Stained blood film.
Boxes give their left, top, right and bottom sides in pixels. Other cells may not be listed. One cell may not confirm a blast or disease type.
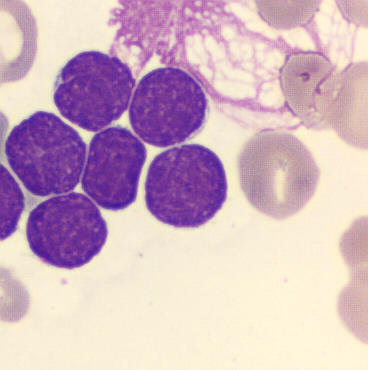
4 cells are marked: follicular lymphoma cell (4).
Follicular lymphoma cell: left=1, top=187, right=112, bottom=267
Follicular lymphoma cell: left=51, top=47, right=131, bottom=130
Follicular lymphoma cell: left=123, top=44, right=211, bottom=148
Follicular lymphoma cell: left=143, top=142, right=228, bottom=230